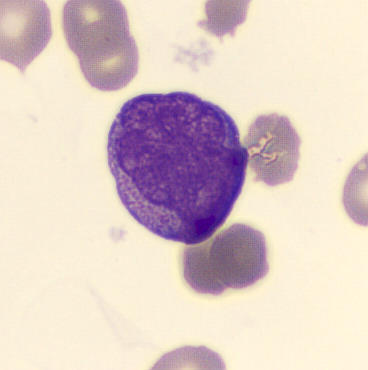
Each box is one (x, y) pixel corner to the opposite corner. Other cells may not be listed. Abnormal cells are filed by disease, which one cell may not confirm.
Blood smear, cell morphology.
Acute promyelocytic leukemia (AML-M3) cell: (102, 88) to (248, 245)